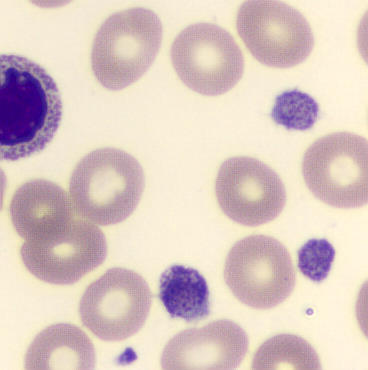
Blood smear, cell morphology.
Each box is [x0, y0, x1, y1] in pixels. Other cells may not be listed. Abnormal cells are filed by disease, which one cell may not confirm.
[143, 231, 208, 340]: giant platelet